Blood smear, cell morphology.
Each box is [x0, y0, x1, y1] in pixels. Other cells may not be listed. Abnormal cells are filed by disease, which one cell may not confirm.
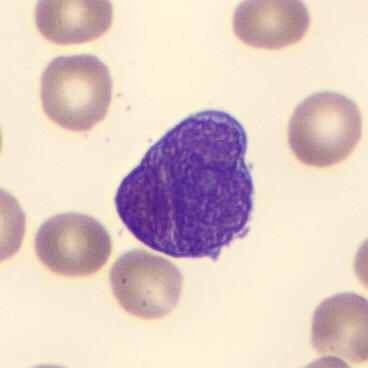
Acute promyelocytic leukemia (AML-M3) cell: [113, 106, 259, 262]